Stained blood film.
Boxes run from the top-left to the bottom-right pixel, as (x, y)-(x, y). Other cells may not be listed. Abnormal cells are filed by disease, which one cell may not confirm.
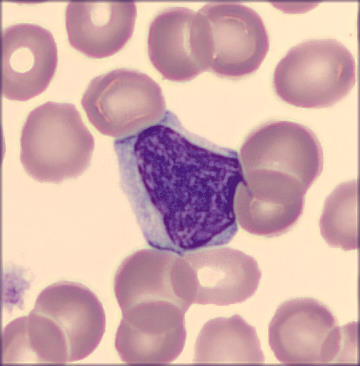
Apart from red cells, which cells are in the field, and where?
Chronic lymphocytic leukemia cell: (113, 106)-(243, 256)